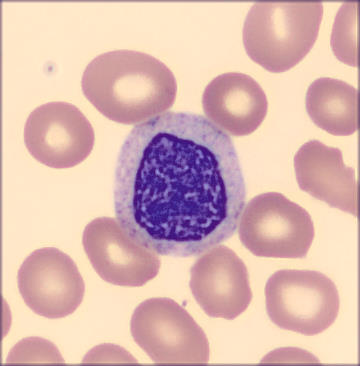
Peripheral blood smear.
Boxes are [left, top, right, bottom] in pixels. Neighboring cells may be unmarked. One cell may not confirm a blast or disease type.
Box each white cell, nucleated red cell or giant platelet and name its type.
Myelocyte: [109, 110, 246, 259]